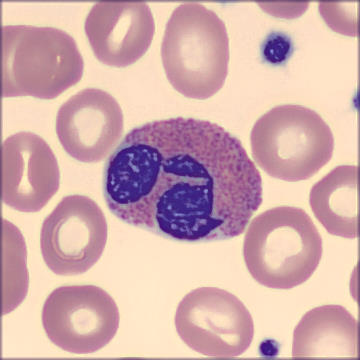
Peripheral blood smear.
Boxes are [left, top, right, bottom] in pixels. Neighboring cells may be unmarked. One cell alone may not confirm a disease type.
Eosinophil: [103, 114, 262, 244]